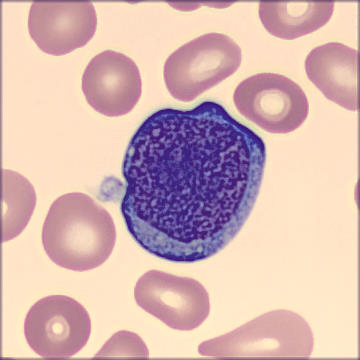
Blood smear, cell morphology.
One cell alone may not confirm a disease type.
Cell type: lymphoblast.